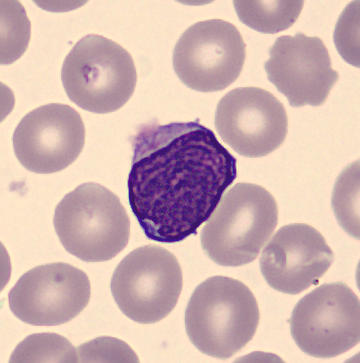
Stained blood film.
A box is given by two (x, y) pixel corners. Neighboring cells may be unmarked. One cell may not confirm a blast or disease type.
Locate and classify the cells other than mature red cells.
Sézary cell: (125, 118)-(236, 243)